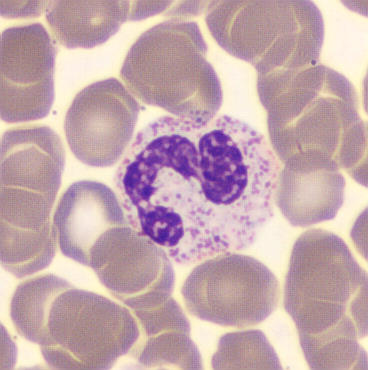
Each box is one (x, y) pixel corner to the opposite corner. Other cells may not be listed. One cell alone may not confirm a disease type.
Blood smear, cell morphology.
(116, 100) to (280, 269): neutrophil